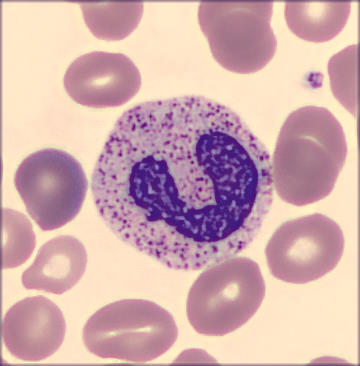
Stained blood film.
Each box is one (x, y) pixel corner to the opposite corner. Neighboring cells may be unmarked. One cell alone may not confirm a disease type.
Neutrophil: (88, 91) to (275, 275)